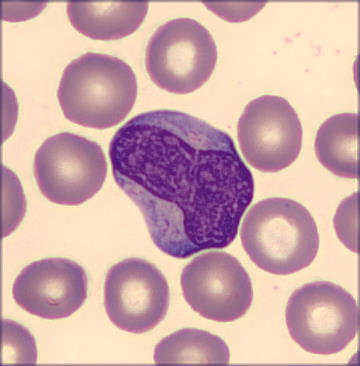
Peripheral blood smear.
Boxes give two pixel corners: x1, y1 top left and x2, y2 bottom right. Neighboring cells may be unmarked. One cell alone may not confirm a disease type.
Hyperbasophilic/activated lymphocyte: x1=108 y1=109 x2=254 y2=260